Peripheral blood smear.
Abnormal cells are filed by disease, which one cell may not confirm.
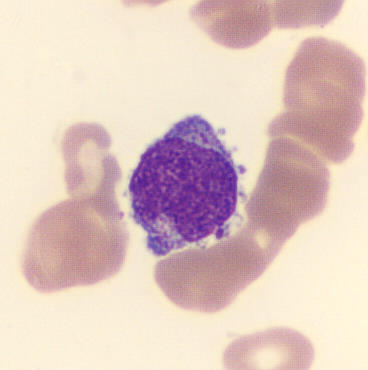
Acute promyelocytic leukemia (AML-M3) cell.